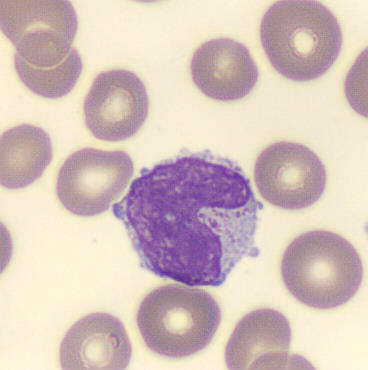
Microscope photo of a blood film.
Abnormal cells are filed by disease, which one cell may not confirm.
This is a large granular lymphocyte.